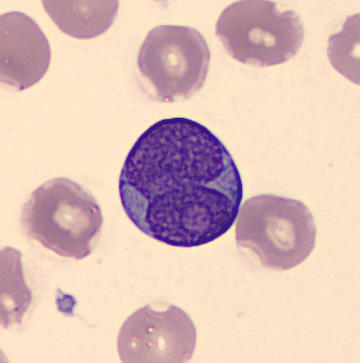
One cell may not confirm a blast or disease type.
Microscope photo of a blood film.
Cell type: myeloblast.